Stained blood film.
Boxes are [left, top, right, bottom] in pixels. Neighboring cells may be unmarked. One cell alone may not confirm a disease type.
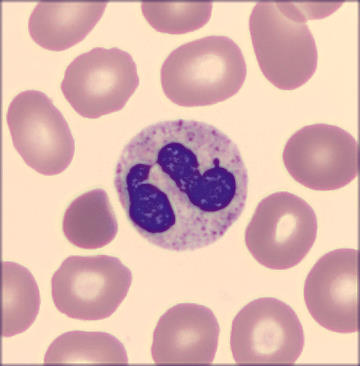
[114, 117, 250, 254]: neutrophil